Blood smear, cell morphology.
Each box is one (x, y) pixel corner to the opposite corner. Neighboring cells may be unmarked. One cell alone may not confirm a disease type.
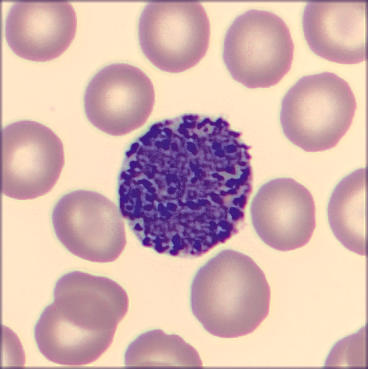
Basophil: (114, 111) to (256, 260)